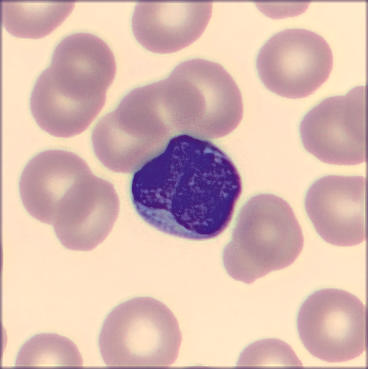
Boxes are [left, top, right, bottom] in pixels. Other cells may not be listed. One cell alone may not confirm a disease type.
Stained blood film.
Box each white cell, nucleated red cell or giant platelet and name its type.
Chronic lymphocytic leukemia cell: [129, 134, 242, 241]